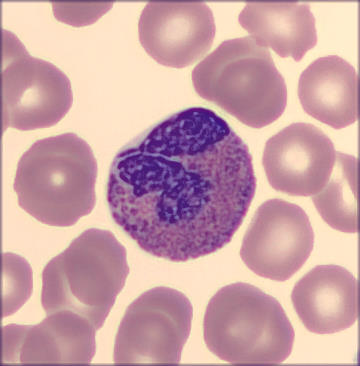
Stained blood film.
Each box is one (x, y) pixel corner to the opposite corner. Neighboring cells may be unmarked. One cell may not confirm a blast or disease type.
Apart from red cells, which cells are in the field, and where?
Eosinophil: (104, 106) to (257, 262)